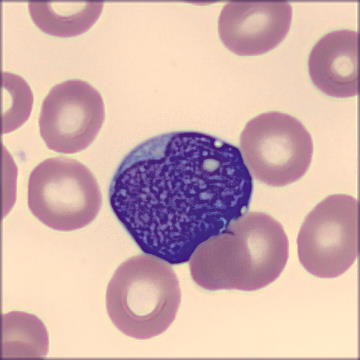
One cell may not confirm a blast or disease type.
Stained blood film.
Cell type: undifferentiated blast.